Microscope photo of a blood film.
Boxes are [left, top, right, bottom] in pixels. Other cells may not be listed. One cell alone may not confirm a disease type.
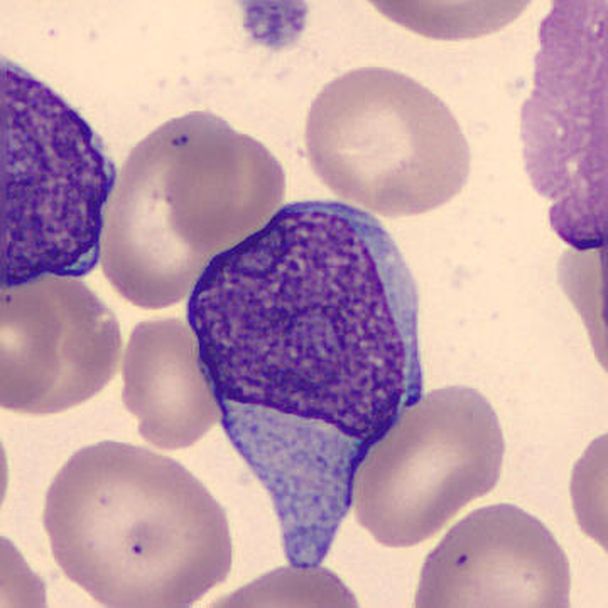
[0, 36, 119, 288]: monocyte
[186, 196, 425, 566]: myeloblast